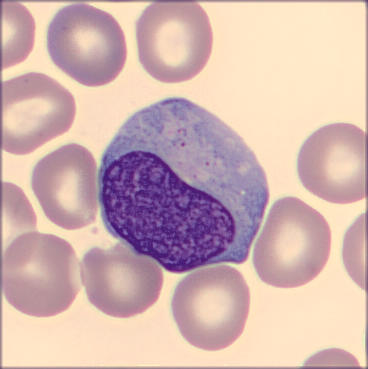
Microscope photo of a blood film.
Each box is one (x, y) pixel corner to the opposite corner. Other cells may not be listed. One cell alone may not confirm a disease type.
Hyperbasophilic/activated lymphocyte: (96, 97) to (268, 276)